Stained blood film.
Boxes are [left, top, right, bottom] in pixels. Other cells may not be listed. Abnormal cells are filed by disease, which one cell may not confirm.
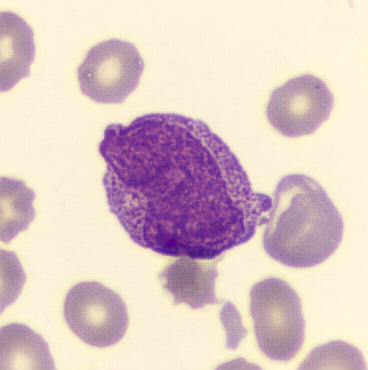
Acute promyelocytic leukemia (AML-M3) cell: [97, 107, 263, 260]